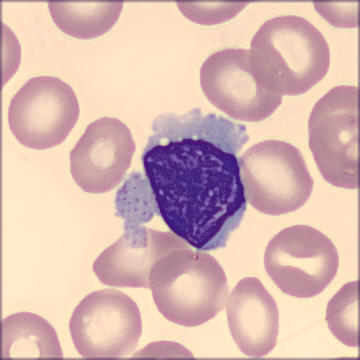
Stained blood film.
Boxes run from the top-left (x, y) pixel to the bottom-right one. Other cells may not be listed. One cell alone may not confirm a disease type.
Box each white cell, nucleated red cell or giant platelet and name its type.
Large granular lymphocyte: (141, 108) to (252, 253)